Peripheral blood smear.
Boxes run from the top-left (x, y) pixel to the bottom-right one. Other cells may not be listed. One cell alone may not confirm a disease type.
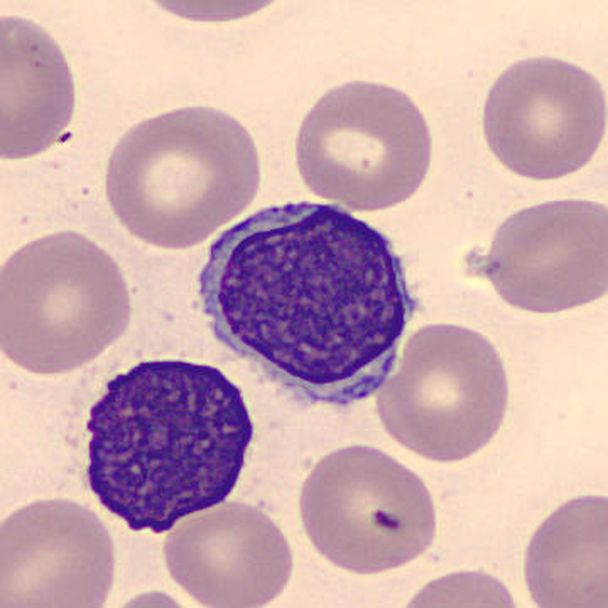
(85, 355) to (253, 532): marginal zone lymphoma cell
(201, 198) to (415, 408): marginal zone lymphoma cell